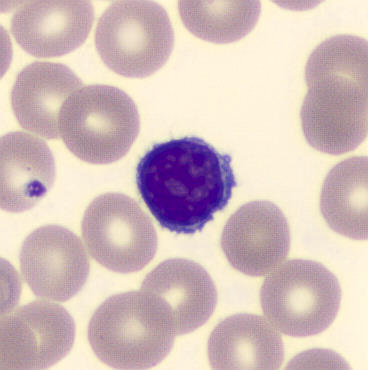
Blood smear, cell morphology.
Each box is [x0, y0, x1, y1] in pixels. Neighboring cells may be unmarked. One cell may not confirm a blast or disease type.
Lymphocyte: [134, 133, 238, 234]